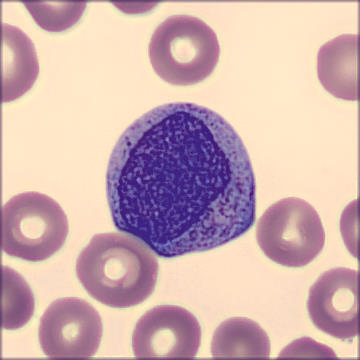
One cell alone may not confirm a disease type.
Peripheral blood smear.
The cell is an acute promyelocytic leukemia (AML-M3) cell.